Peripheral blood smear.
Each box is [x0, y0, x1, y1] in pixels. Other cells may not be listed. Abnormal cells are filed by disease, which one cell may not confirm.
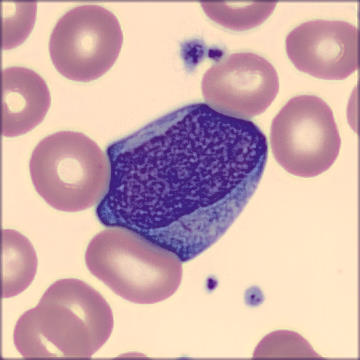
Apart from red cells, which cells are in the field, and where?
Myeloblast: [93, 100, 270, 263]